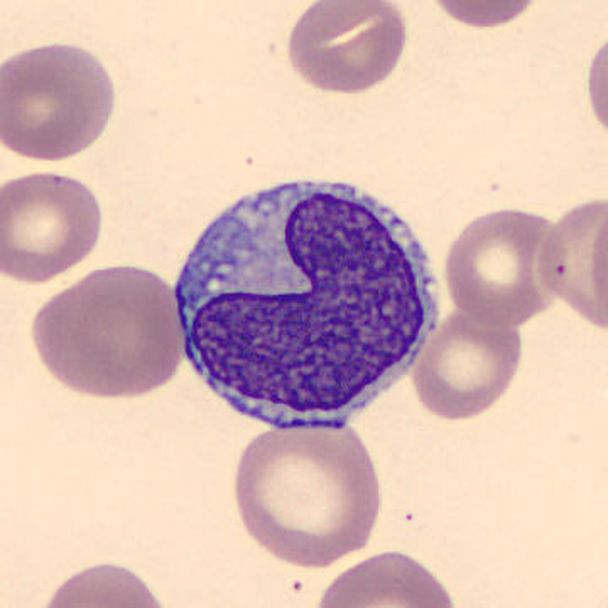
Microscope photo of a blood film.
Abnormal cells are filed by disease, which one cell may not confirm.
Cell type: monoblast.